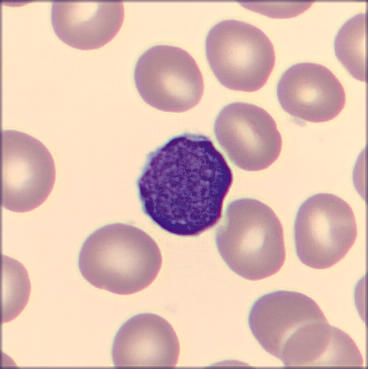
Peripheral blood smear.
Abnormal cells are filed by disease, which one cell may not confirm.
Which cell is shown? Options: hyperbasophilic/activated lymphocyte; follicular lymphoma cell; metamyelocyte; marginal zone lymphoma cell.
The cell is a follicular lymphoma cell.